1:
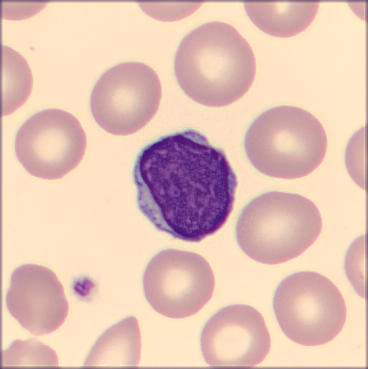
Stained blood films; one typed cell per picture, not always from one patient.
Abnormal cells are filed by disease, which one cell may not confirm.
Lymphocyte.
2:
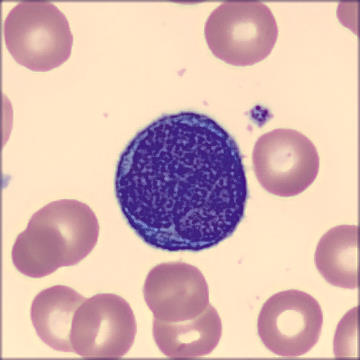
Acute promyelocytic leukemia (AML-M3) cell.
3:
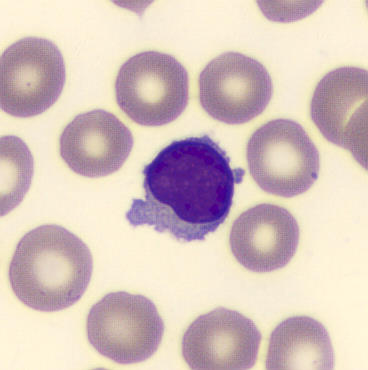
Lymphocyte.
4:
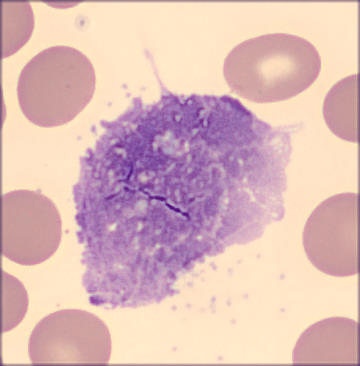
Lysed cell.
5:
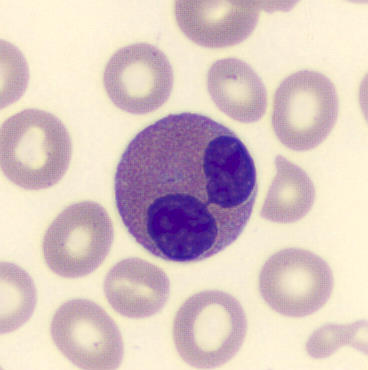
Eosinophil.
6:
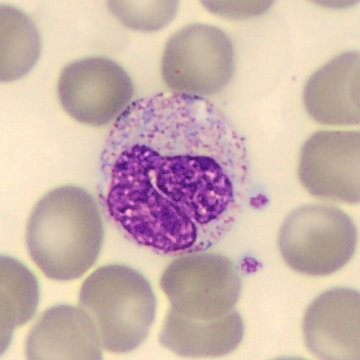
Neutrophil.